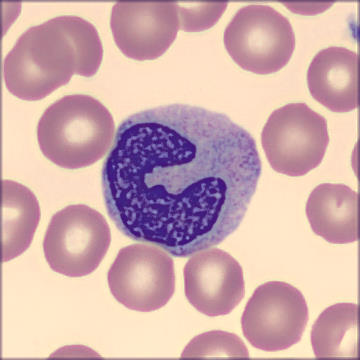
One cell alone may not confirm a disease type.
Microscope photo of a blood film.
The cell is a monocyte.